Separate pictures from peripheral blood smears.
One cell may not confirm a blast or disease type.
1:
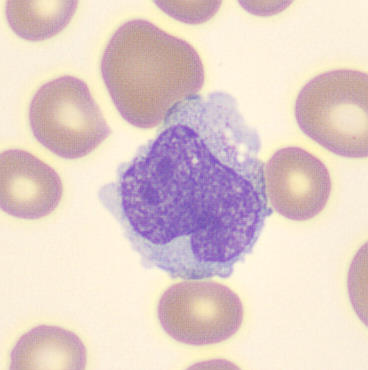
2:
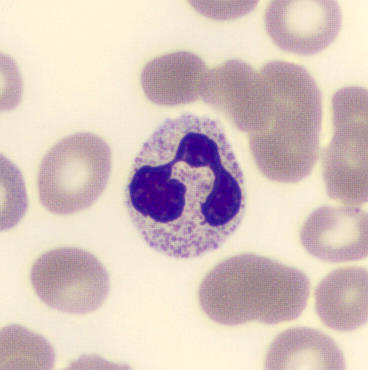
1: monocyte
2: neutrophil